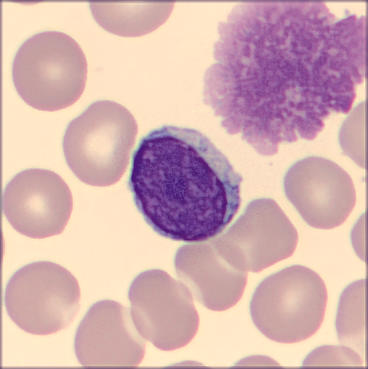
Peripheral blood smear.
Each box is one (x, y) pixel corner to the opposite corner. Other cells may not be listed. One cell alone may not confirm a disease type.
(128, 123) to (242, 242): chronic lymphocytic leukemia cell
(175, 7) to (354, 135): lysed cell